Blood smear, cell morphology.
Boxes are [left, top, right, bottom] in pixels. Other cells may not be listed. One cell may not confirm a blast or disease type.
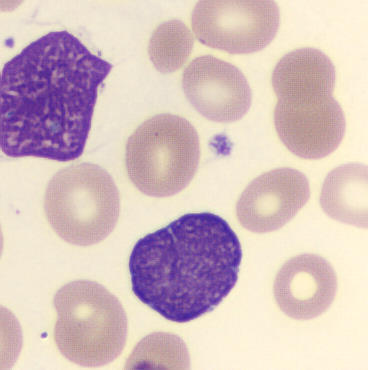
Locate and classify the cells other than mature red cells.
Lysed cell: [0, 28, 114, 166]
Mantle cell lymphoma cell: [127, 209, 244, 323]